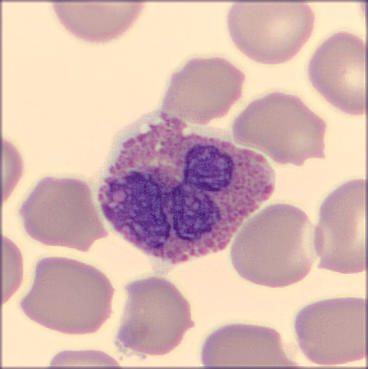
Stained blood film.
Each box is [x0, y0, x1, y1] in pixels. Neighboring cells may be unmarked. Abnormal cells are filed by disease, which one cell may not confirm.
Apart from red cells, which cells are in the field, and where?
Eosinophil: [94, 110, 273, 266]